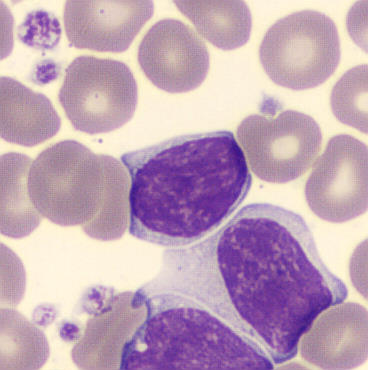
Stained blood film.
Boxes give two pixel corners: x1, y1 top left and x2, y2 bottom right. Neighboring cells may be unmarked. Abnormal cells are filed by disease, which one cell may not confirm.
x1=126 y1=130 x2=251 y2=248: chronic lymphocytic leukemia cell
x1=195 y1=192 x2=318 y2=332: chronic lymphocytic leukemia cell